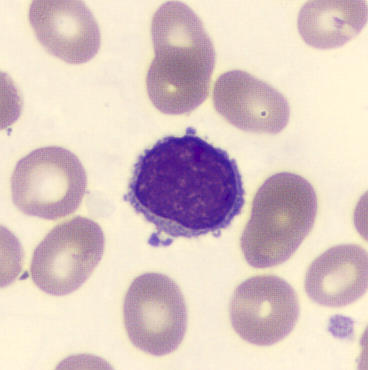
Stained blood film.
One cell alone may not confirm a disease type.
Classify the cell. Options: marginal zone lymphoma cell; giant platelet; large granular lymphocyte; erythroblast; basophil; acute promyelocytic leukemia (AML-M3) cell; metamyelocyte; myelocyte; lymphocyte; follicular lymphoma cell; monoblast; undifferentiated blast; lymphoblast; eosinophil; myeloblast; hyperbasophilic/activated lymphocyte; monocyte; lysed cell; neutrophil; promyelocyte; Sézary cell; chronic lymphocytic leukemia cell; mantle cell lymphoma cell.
The cell is a lymphocyte.